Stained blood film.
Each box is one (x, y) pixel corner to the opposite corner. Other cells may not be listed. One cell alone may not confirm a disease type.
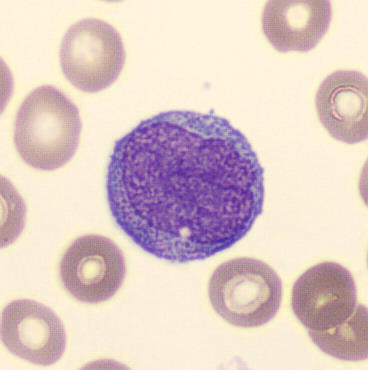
(101, 107) to (268, 266): monoblast